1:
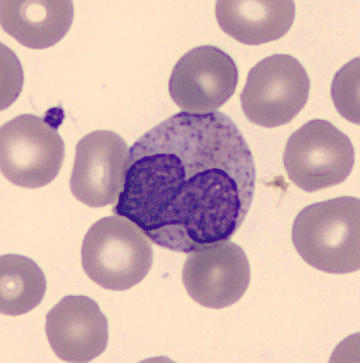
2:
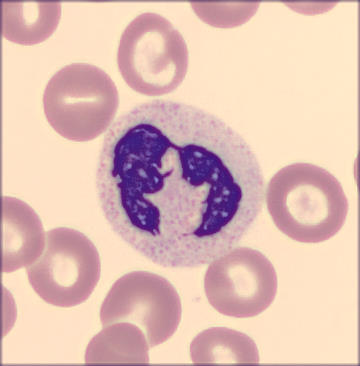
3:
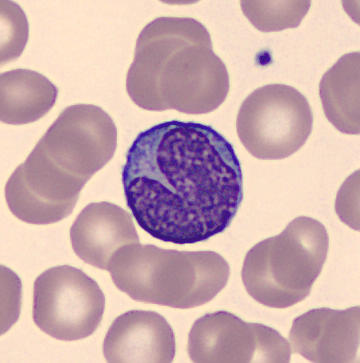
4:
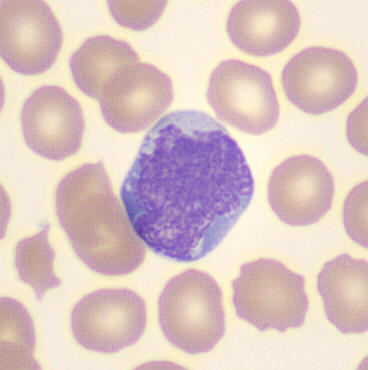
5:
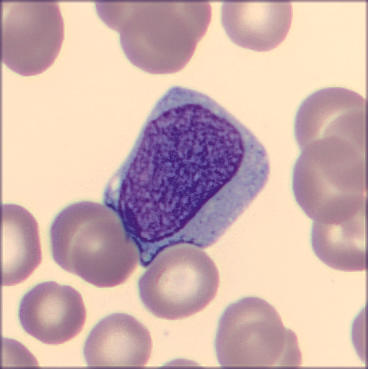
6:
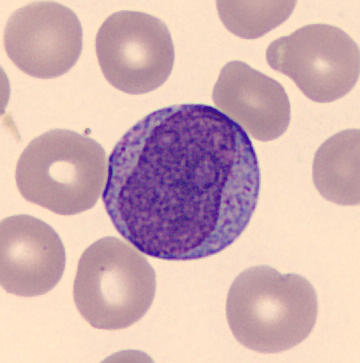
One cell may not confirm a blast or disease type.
Cells from blood smears; they may come from different patients.
1: metamyelocyte
2: neutrophil
3: hyperbasophilic/activated lymphocyte
4: undifferentiated blast
5: myeloblast
6: monoblast